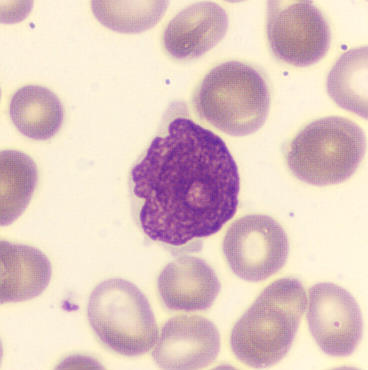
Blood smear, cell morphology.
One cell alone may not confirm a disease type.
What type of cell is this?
Lymphoblast.